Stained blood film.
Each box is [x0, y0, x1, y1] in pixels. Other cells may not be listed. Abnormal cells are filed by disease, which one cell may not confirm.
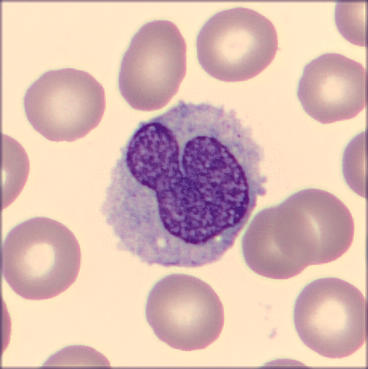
[101, 101, 263, 271]: monocyte